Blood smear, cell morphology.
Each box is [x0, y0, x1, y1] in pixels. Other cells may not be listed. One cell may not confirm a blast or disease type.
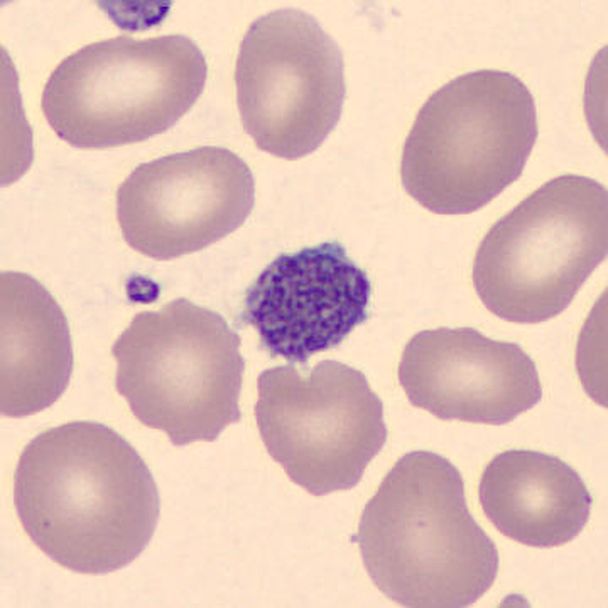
Giant platelet: [243, 238, 373, 364]